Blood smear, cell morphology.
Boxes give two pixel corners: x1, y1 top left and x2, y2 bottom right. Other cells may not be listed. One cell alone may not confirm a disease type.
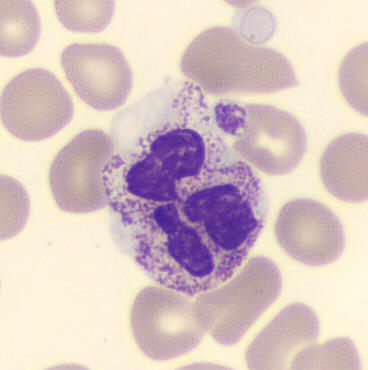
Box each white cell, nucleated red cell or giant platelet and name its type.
Neutrophil: x1=98 y1=80 x2=266 y2=300